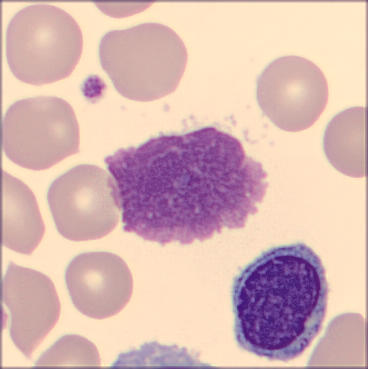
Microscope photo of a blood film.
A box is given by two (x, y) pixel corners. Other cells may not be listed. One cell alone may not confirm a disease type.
(104, 126)-(265, 247): lysed cell
(226, 232)-(328, 355): marginal zone lymphoma cell